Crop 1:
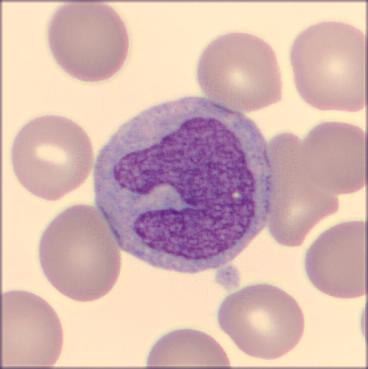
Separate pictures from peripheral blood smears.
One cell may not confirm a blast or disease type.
Monocyte.
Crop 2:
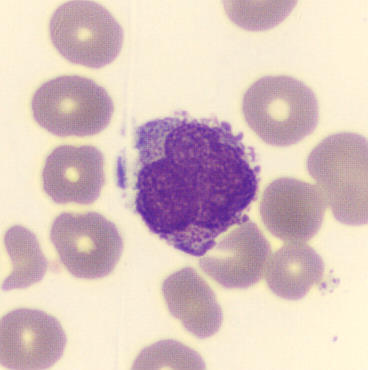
Acute promyelocytic leukemia (AML-M3) cell.